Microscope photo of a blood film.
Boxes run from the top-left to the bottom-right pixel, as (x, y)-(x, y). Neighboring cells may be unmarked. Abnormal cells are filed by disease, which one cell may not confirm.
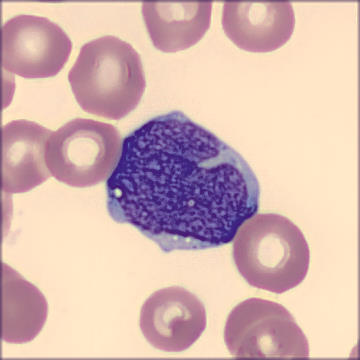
Undifferentiated blast: (103, 109)-(261, 254)